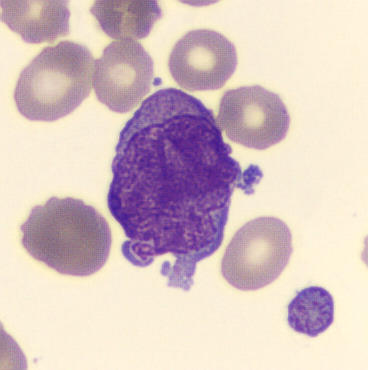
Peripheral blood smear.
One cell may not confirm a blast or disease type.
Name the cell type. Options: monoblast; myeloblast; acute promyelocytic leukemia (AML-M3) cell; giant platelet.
The cell is an acute promyelocytic leukemia (AML-M3) cell.